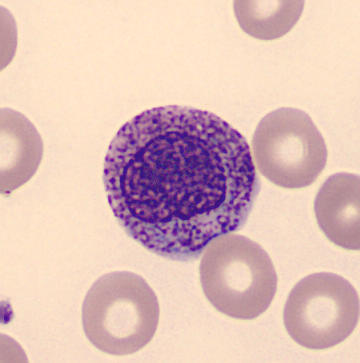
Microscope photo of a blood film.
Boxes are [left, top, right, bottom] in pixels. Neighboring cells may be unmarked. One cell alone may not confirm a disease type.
Myelocyte: [100, 102, 257, 263]